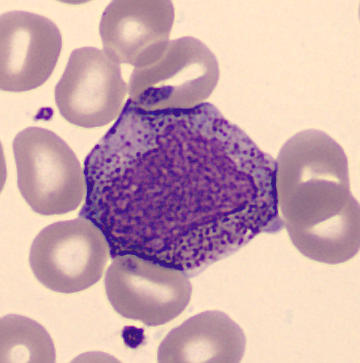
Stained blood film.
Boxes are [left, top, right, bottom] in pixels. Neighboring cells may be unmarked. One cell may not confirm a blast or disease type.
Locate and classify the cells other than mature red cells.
Promyelocyte: [80, 86, 276, 281]